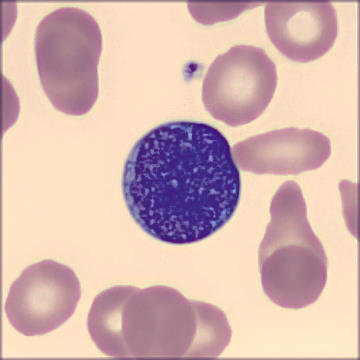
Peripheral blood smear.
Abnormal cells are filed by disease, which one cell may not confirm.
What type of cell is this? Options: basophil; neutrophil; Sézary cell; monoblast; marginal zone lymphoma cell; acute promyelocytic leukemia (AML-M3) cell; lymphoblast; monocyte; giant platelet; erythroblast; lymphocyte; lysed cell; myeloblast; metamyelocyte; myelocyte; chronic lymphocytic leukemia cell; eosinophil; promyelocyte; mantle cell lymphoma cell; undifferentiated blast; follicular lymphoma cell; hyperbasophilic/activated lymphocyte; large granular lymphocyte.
Undifferentiated blast.